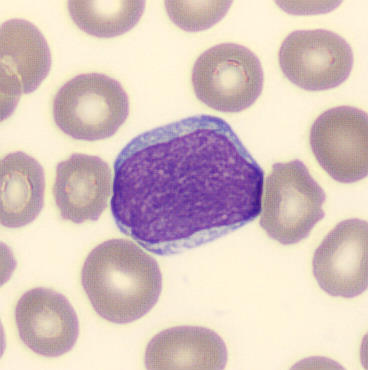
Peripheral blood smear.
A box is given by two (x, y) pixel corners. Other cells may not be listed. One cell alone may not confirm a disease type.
Myeloblast: (108, 108)-(268, 257)